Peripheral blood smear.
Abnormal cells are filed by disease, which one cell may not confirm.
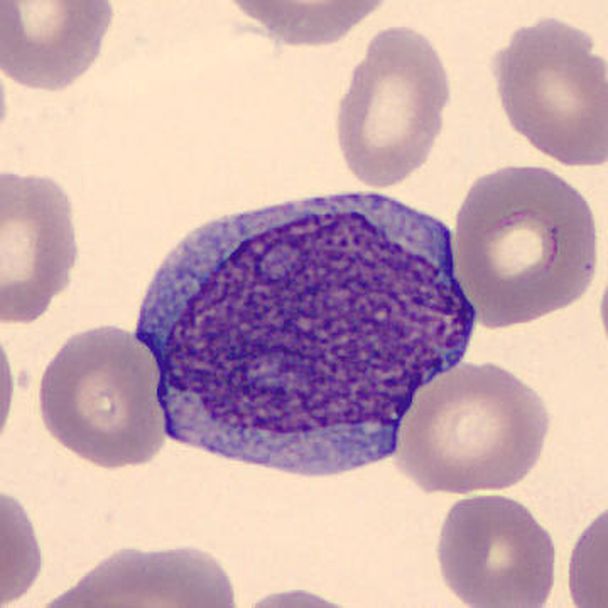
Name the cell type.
This is a myeloblast.